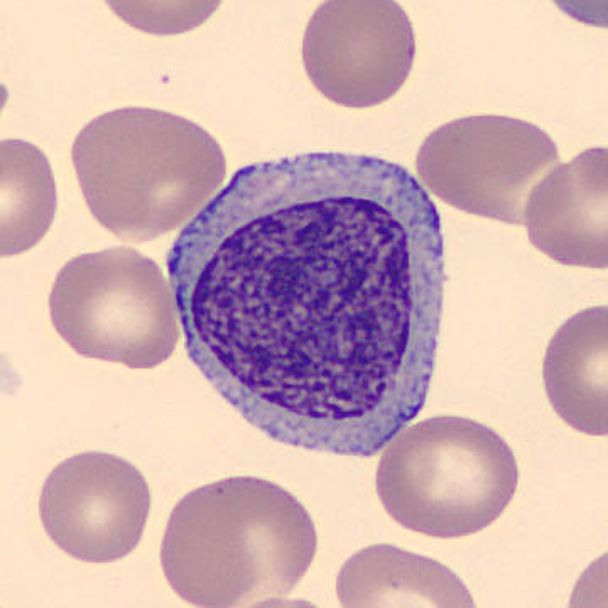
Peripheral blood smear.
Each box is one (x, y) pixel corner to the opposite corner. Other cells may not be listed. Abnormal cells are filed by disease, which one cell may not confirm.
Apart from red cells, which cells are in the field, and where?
Monoblast: (166, 144) to (450, 462)